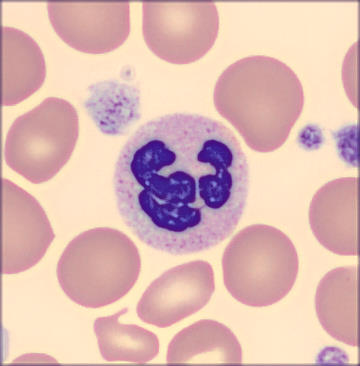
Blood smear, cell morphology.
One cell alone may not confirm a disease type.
Classified as a neutrophil.